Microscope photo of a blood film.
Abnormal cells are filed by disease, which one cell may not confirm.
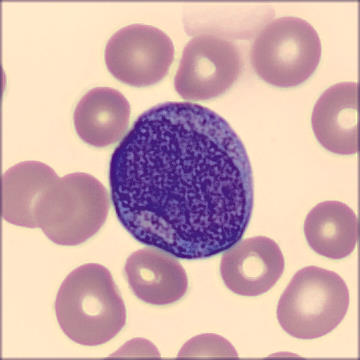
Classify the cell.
Acute promyelocytic leukemia (AML-M3) cell.